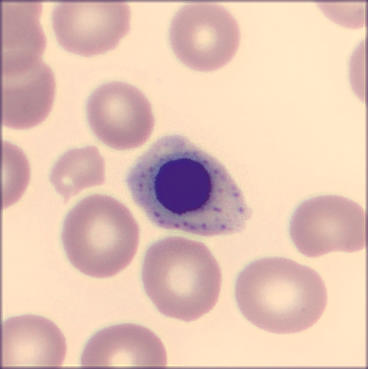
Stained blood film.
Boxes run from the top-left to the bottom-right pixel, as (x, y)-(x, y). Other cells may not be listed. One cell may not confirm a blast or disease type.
Erythroblast: (128, 134)-(246, 237)